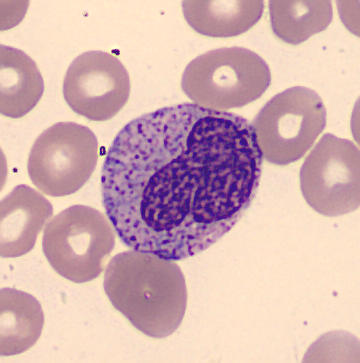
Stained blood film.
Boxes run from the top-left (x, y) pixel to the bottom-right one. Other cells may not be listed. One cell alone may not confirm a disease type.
Metamyelocyte: (100, 99) to (265, 262)